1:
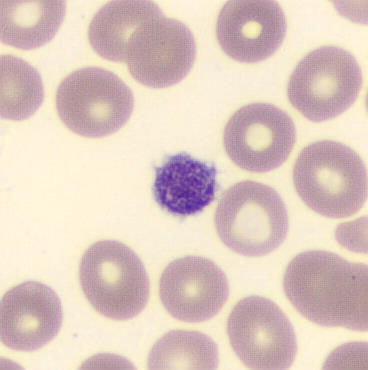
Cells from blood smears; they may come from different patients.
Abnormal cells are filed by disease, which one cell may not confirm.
Giant platelet.
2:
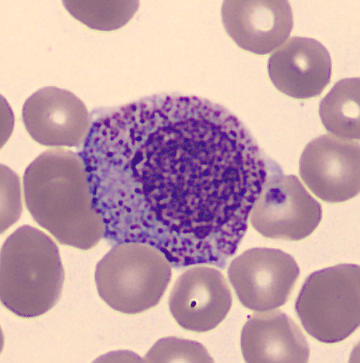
Promyelocyte.
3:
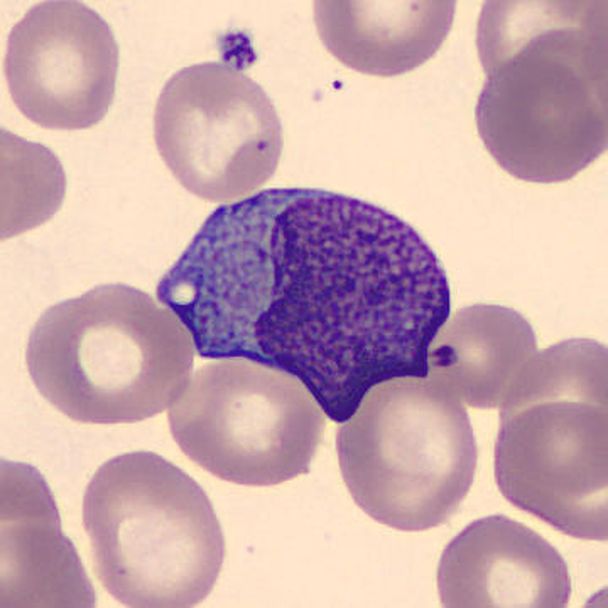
Myeloblast.
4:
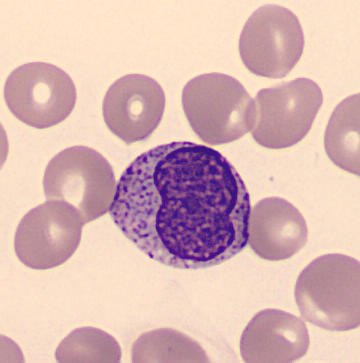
Metamyelocyte.